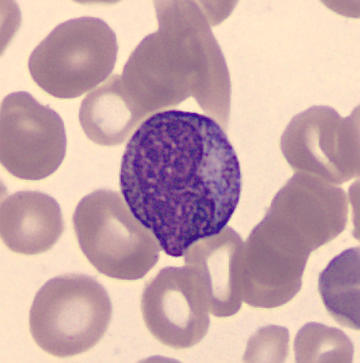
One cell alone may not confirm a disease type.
Peripheral blood smear.
Myelocyte.